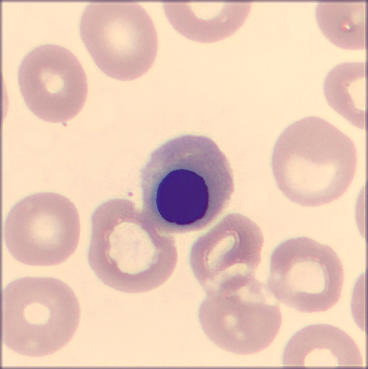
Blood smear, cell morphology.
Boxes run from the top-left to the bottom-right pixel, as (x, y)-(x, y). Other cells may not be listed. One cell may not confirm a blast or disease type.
(139, 133)-(232, 233): erythroblast